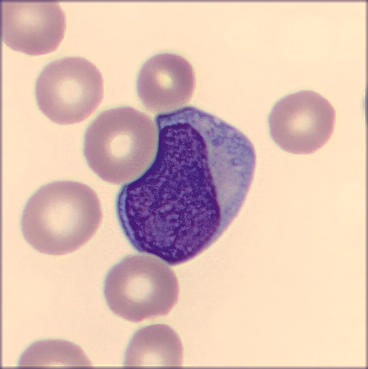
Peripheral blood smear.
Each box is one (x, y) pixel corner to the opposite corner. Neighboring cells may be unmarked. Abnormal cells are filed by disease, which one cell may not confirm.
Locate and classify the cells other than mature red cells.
Myeloblast: (115, 106) to (257, 266)